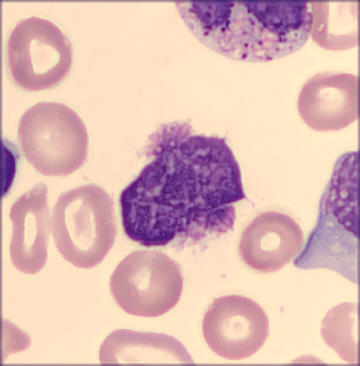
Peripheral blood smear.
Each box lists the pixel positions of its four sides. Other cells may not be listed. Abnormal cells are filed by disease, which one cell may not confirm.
Chronic lymphocytic leukemia cell: left=0, top=131, right=18, bottom=205
Lysed cell: left=103, top=109, right=243, bottom=244